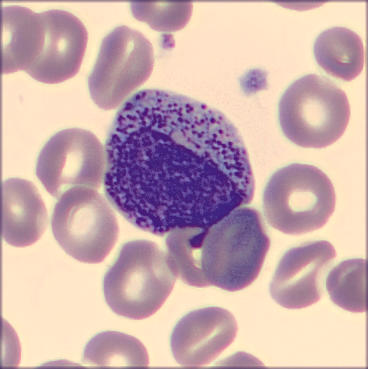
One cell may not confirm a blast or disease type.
Peripheral blood smear.
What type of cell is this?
The cell is a myelocyte.